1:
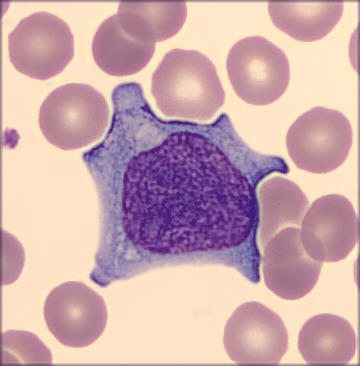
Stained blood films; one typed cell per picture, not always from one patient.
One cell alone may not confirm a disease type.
Hyperbasophilic/activated lymphocyte.
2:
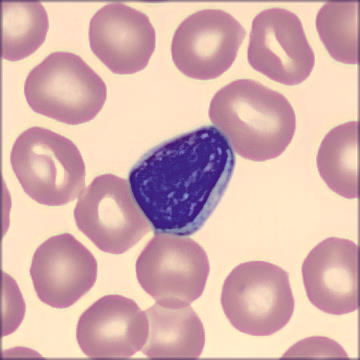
Chronic lymphocytic leukemia cell.
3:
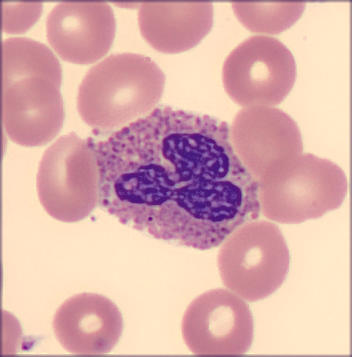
Eosinophil.